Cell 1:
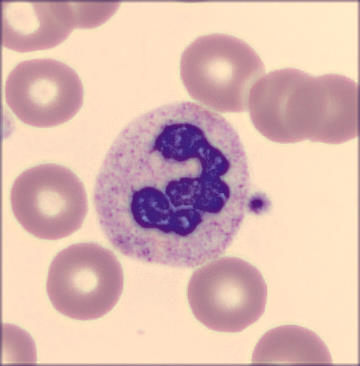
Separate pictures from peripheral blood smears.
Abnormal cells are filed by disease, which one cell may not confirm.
Neutrophil.
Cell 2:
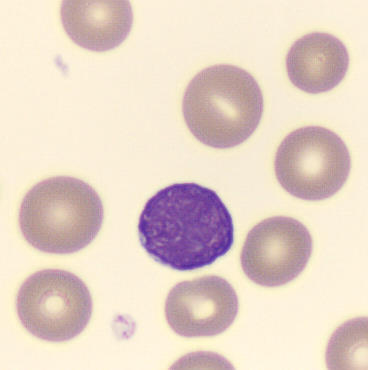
Follicular lymphoma cell.
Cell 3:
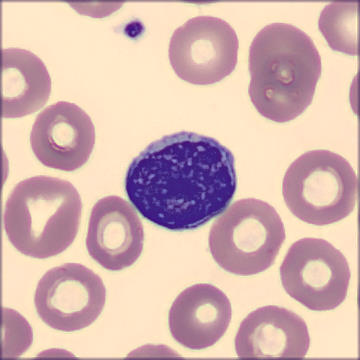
Lymphocyte.